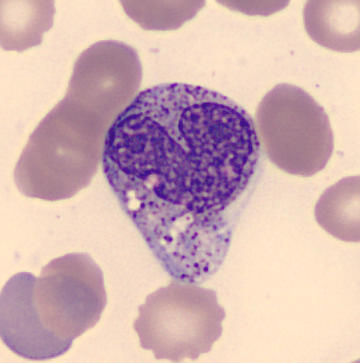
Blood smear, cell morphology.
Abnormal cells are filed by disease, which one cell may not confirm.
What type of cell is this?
The cell is a metamyelocyte.